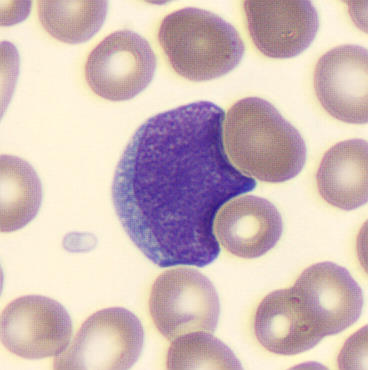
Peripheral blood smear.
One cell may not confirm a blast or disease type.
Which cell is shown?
Myeloblast.